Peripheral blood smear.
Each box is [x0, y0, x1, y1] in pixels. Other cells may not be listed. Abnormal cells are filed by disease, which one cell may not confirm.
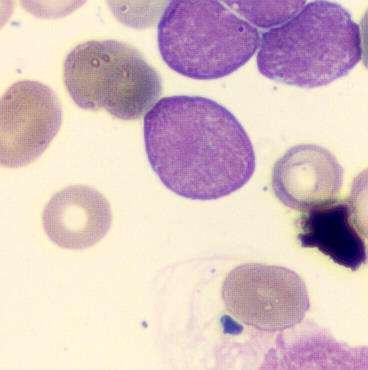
Lymphoblast: [142, 91, 257, 203]
Lymphoblast: [156, 0, 258, 83]
Lymphoblast: [251, 1, 364, 91]
3 cells are marked: lymphoblast (3).